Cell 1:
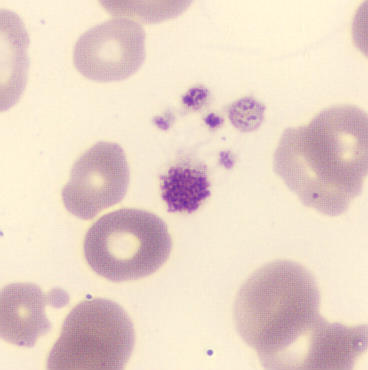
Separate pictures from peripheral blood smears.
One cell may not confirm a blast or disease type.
Giant platelet.
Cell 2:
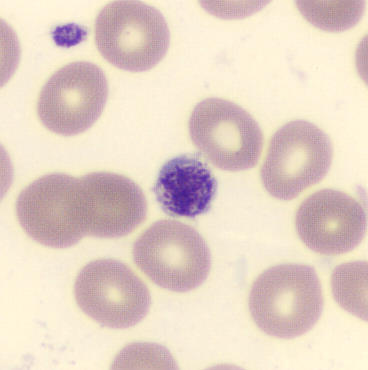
Giant platelet.
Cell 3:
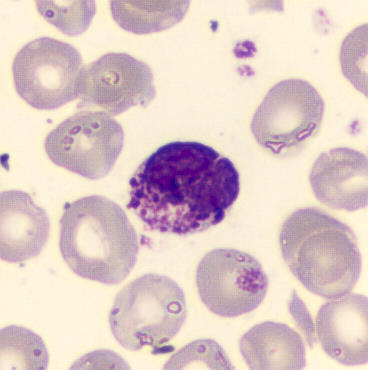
Basophil.
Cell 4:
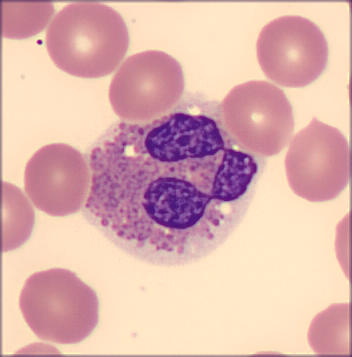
Eosinophil.